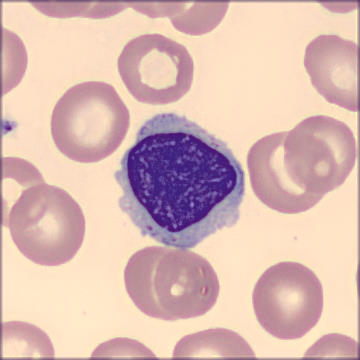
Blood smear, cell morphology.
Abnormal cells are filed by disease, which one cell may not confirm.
Large granular lymphocyte.